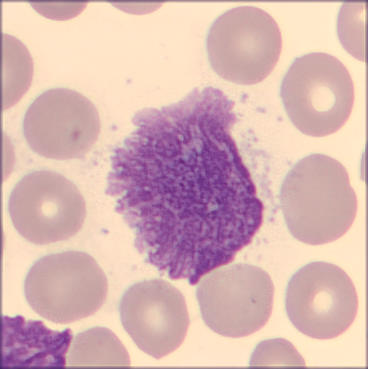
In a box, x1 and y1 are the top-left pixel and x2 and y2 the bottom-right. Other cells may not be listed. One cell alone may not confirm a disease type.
Stained blood film.
x1=104 y1=90 x2=264 y2=282: lysed cell